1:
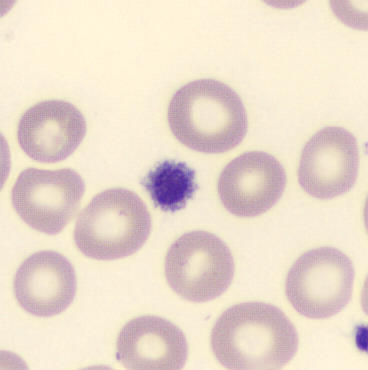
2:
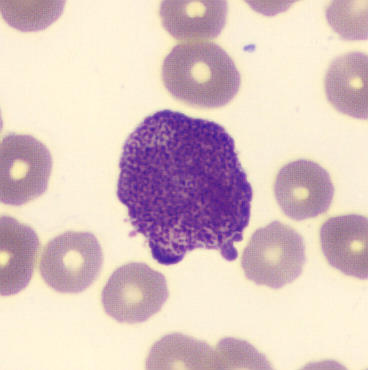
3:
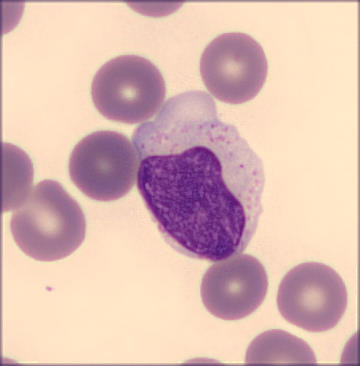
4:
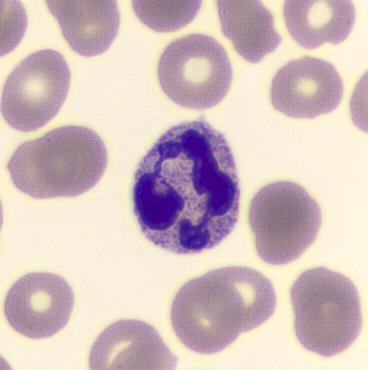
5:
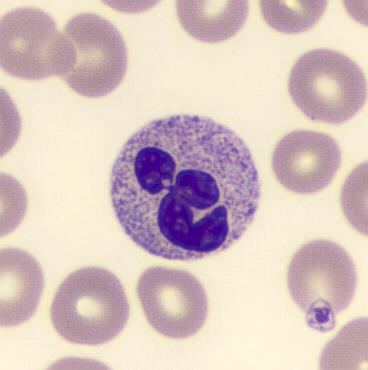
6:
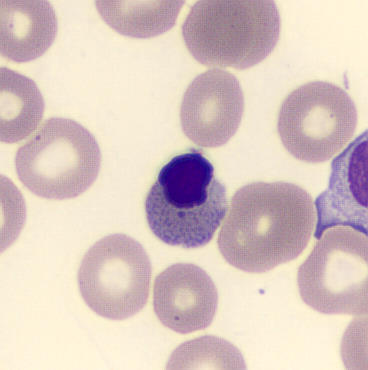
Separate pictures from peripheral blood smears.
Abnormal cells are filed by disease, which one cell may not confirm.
1: giant platelet
2: acute promyelocytic leukemia (AML-M3) cell
3: large granular lymphocyte
4: neutrophil
5: neutrophil
6: erythroblast